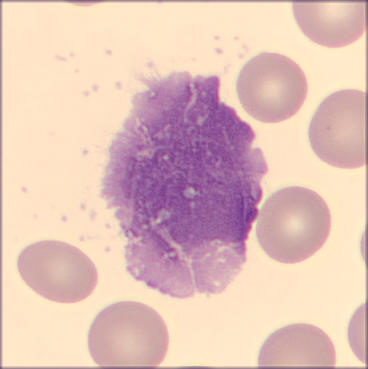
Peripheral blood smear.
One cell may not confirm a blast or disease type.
The cell is a lysed cell.